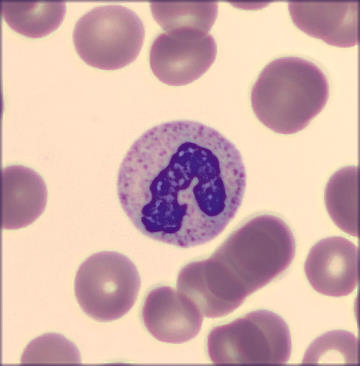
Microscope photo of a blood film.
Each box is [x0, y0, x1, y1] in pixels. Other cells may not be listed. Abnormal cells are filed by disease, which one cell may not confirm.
Neutrophil: [116, 118, 249, 250]